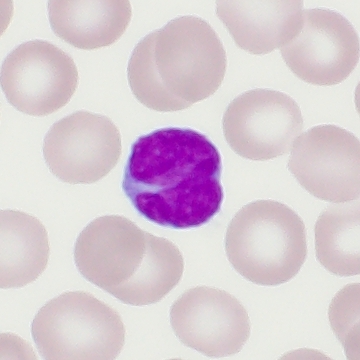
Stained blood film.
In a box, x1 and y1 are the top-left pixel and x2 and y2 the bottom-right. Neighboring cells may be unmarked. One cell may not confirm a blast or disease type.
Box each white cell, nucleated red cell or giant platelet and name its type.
Follicular lymphoma cell: x1=120 y1=121 x2=225 y2=230